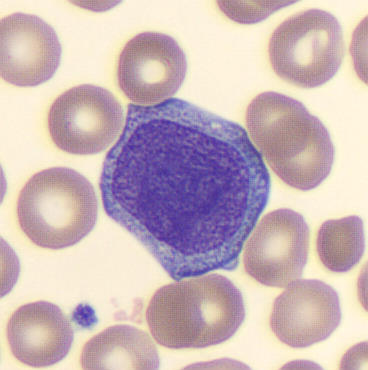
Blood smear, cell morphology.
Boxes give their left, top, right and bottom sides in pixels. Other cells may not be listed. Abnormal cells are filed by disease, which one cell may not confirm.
Monoblast: left=94, top=92, right=273, bottom=282